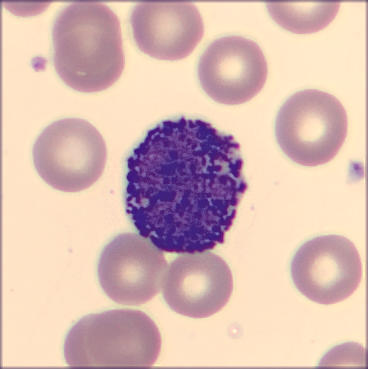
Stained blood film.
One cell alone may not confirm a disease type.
Basophil.